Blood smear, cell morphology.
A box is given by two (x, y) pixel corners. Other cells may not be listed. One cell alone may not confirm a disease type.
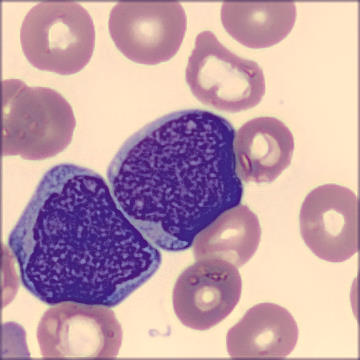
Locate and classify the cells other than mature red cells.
Undifferentiated blast: (5, 162)-(163, 310)
Undifferentiated blast: (107, 106)-(245, 252)